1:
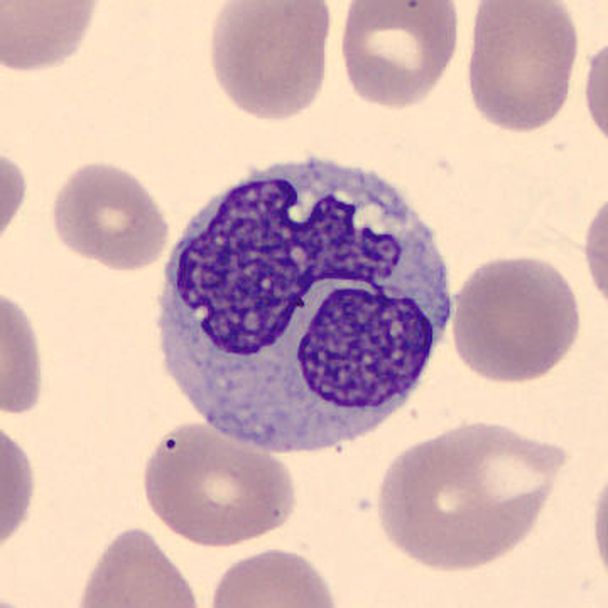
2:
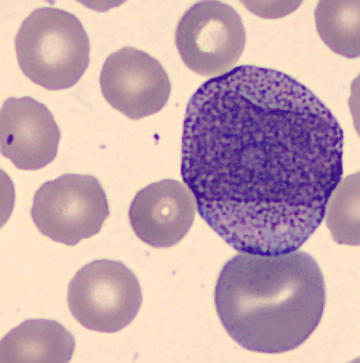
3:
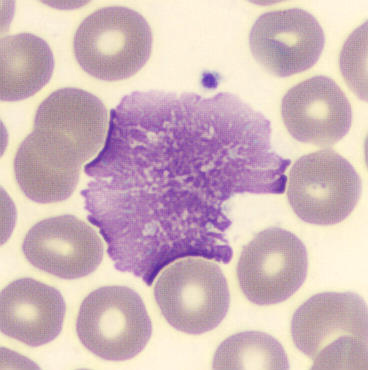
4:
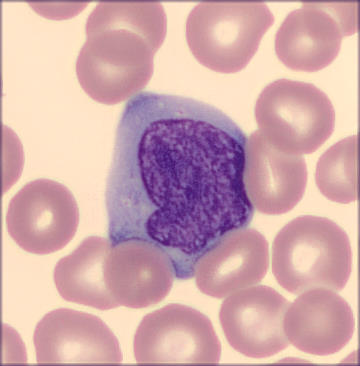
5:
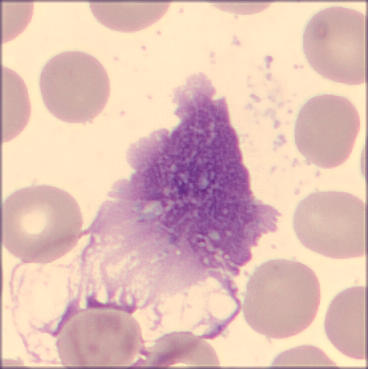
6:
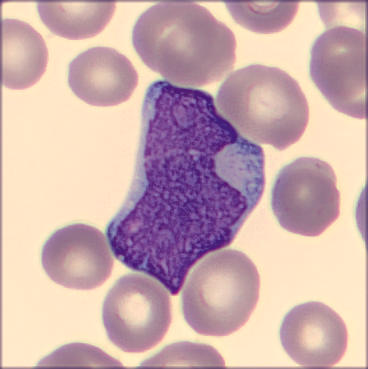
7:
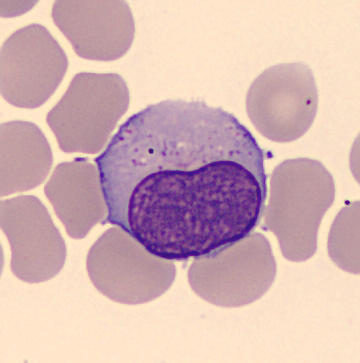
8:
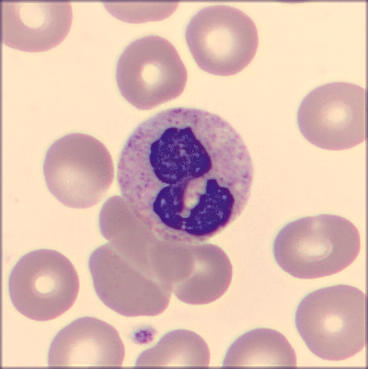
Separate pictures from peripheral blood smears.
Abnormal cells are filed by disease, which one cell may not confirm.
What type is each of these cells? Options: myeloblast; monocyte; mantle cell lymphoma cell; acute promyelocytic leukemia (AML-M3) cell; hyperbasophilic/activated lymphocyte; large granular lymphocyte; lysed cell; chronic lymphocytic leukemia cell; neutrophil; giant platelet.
1: monocyte
2: acute promyelocytic leukemia (AML-M3) cell
3: lysed cell
4: hyperbasophilic/activated lymphocyte
5: lysed cell
6: myeloblast
7: large granular lymphocyte
8: neutrophil